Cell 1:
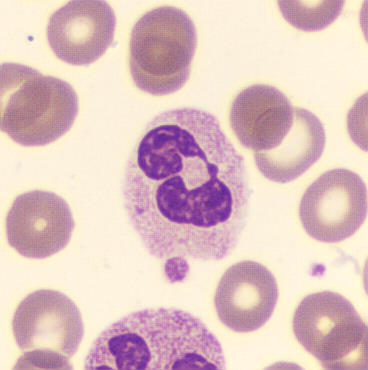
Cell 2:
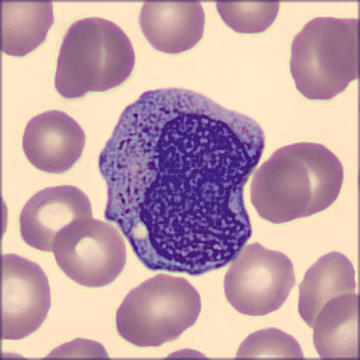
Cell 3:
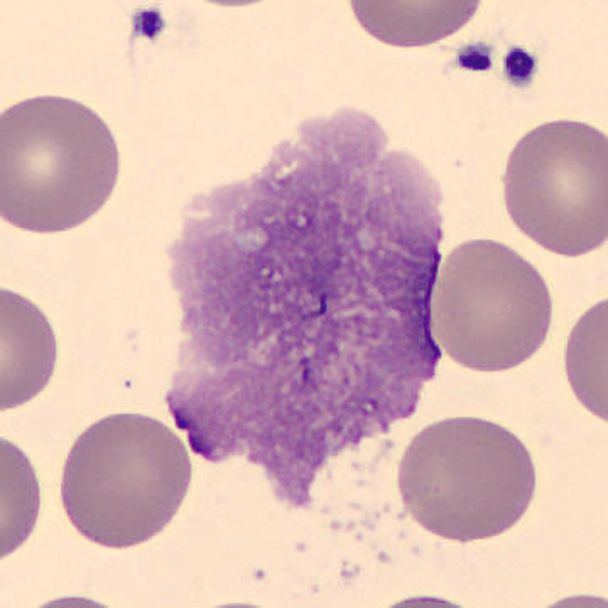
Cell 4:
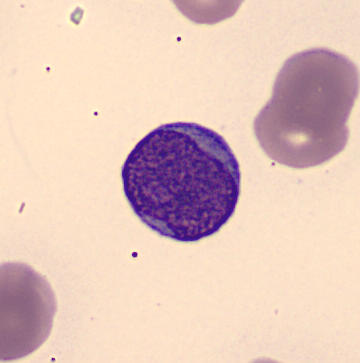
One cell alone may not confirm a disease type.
Stained blood films; one typed cell per picture, not always from one patient.
Cell 1: neutrophil
Cell 2: acute promyelocytic leukemia (AML-M3) cell
Cell 3: lysed cell
Cell 4: monoblast